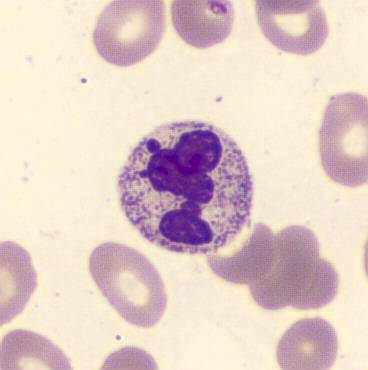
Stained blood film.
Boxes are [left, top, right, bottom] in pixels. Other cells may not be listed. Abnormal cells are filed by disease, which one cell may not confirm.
[114, 117, 255, 258]: neutrophil